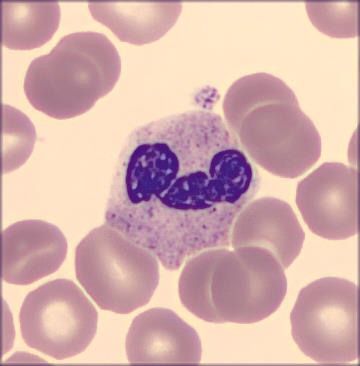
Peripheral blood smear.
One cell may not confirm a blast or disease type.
Cell type: neutrophil.